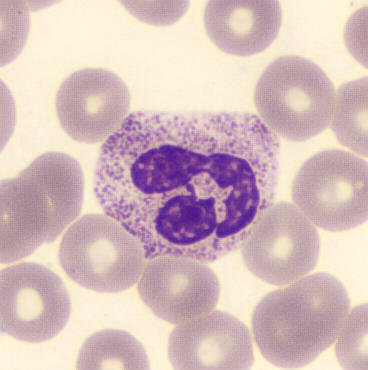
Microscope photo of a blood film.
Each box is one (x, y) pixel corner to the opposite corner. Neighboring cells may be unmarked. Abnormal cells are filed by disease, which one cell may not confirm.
(92, 102) to (282, 264): neutrophil